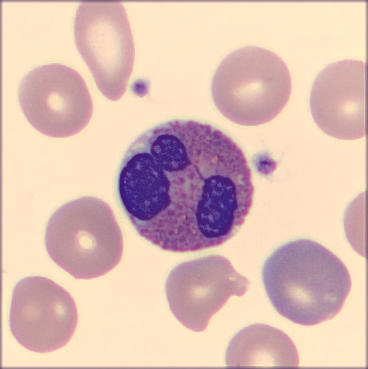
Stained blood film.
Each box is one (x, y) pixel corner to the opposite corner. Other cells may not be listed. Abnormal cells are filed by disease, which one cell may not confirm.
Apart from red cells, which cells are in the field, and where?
Eosinophil: (115, 117) to (255, 255)